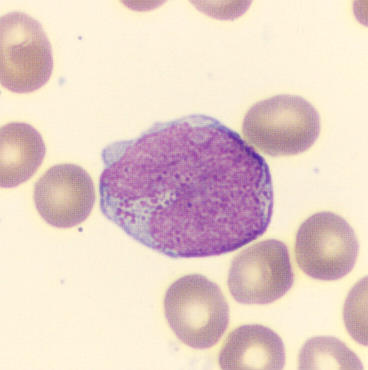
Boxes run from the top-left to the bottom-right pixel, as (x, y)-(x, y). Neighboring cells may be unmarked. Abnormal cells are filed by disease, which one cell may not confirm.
Stained blood film.
(96, 110)-(277, 261): acute promyelocytic leukemia (AML-M3) cell